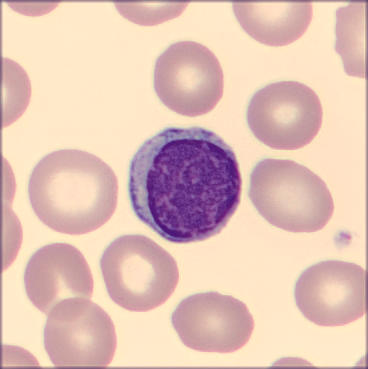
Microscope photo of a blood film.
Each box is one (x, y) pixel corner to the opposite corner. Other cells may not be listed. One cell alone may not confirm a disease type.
Lymphocyte: (127, 124) to (242, 243)